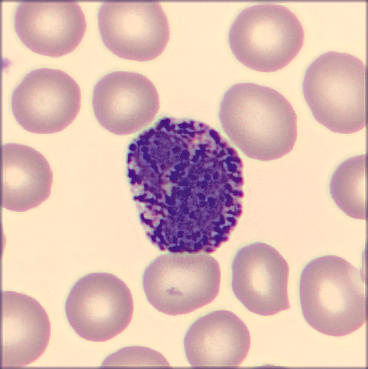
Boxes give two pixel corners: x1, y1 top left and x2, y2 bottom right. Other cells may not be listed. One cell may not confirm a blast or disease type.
Microscope photo of a blood film.
x1=123 y1=115 x2=246 y2=255: basophil